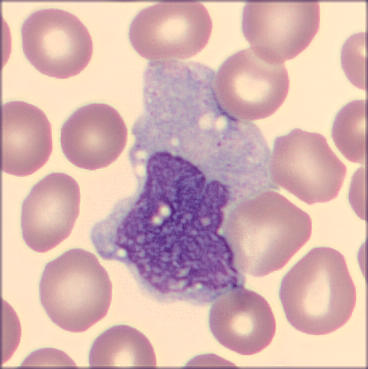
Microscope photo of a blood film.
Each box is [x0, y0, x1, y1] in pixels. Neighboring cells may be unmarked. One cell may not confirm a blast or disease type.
[91, 60, 268, 310]: monocyte